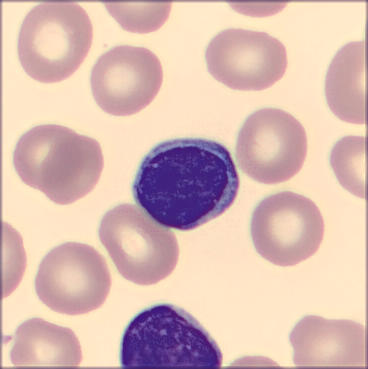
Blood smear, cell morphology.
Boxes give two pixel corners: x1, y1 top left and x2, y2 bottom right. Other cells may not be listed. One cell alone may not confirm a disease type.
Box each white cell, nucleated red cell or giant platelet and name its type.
Chronic lymphocytic leukemia cell: x1=118 y1=302 x2=223 y2=368
Chronic lymphocytic leukemia cell: x1=131 y1=135 x2=240 y2=230